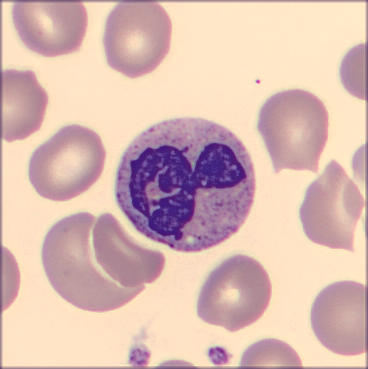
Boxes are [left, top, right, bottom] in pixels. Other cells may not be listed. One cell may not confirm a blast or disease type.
Blood smear, cell morphology.
Neutrophil: [113, 115, 258, 255]